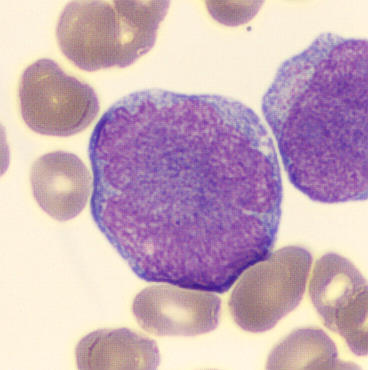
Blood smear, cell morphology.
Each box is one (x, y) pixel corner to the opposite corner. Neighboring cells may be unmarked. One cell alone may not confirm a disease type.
Acute promyelocytic leukemia (AML-M3) cell: (85, 84) to (283, 296)
Acute promyelocytic leukemia (AML-M3) cell: (238, 10) to (368, 212)